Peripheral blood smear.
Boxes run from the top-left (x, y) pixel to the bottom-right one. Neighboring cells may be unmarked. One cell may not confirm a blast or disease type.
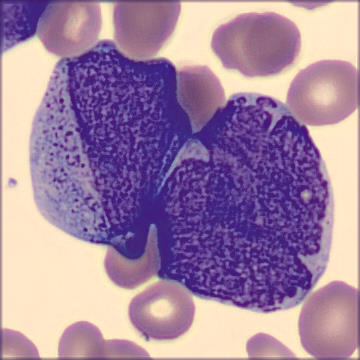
(4, 28) to (167, 262): acute promyelocytic leukemia (AML-M3) cell
(153, 83) to (338, 318): acute promyelocytic leukemia (AML-M3) cell